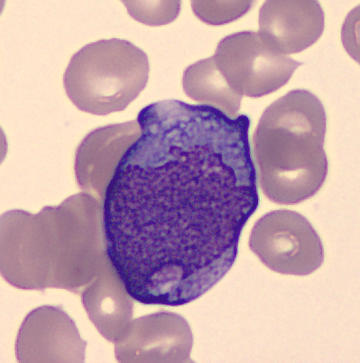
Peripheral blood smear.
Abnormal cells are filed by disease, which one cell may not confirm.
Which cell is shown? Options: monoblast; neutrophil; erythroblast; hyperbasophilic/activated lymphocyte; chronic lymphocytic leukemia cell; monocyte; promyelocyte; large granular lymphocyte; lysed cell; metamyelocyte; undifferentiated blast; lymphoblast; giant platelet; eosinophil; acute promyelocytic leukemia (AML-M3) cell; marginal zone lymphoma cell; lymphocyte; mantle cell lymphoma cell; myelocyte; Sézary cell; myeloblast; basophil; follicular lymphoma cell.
Myeloblast.